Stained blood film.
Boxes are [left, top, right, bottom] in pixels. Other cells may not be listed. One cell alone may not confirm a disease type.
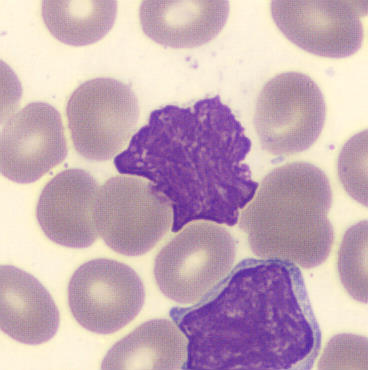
Lysed cell: [116, 93, 257, 232]